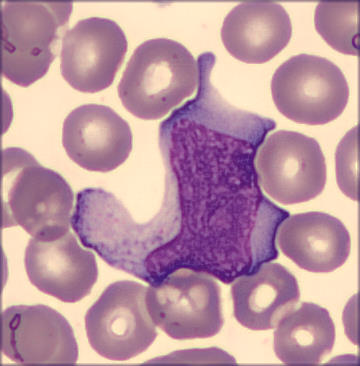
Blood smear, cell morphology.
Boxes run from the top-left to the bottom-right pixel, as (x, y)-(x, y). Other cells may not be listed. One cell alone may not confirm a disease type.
Hyperbasophilic/activated lymphocyte: (100, 93)-(284, 283)